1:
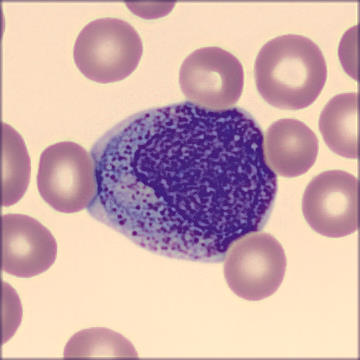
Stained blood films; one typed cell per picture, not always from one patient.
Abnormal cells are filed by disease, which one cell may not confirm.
Promyelocyte.
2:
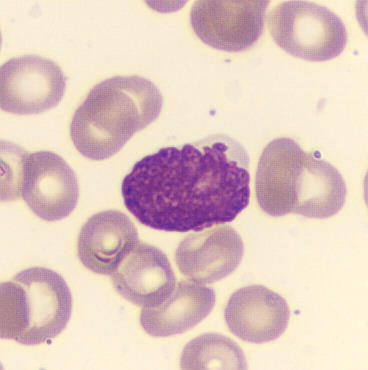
Lymphoblast.
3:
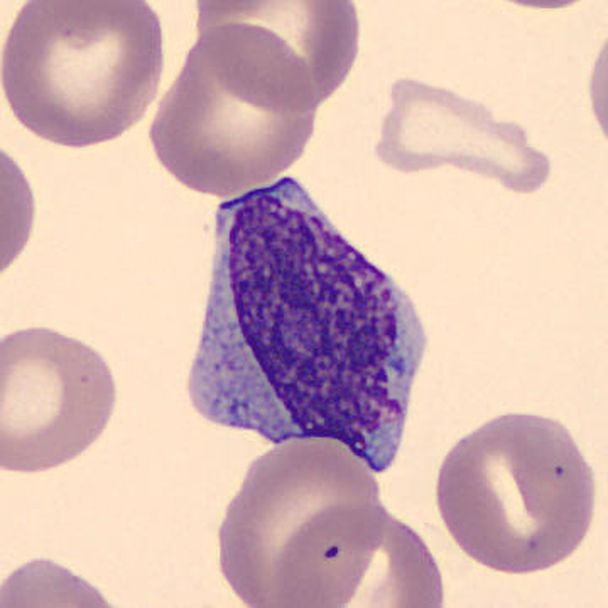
Myeloblast.